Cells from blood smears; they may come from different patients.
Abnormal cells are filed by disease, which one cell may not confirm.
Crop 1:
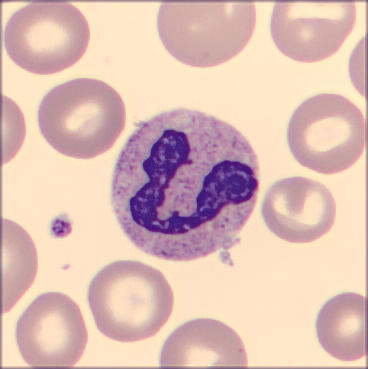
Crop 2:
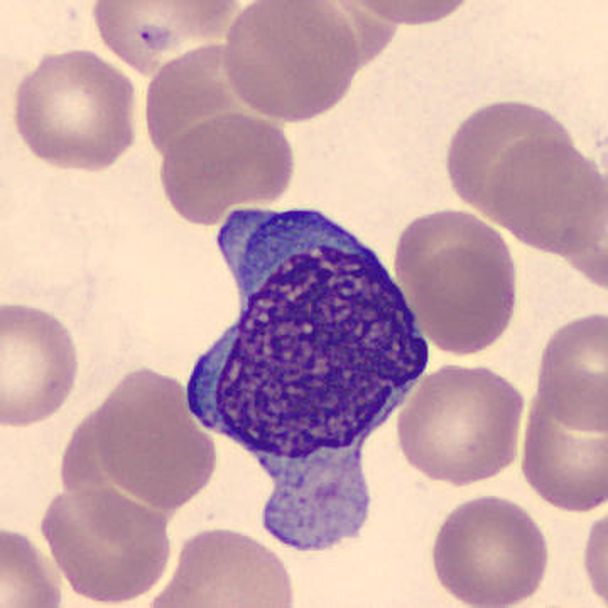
Crop 1: neutrophil
Crop 2: hyperbasophilic/activated lymphocyte